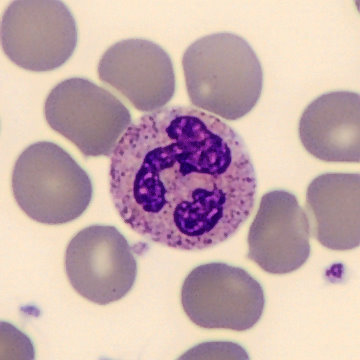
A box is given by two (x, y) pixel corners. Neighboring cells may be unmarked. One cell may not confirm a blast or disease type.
Stained blood film.
(107, 103)-(258, 252): neutrophil